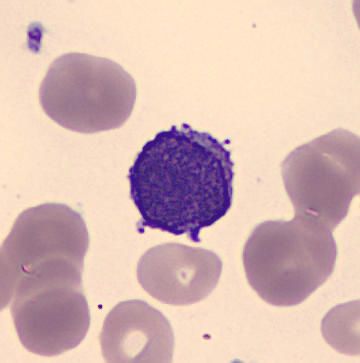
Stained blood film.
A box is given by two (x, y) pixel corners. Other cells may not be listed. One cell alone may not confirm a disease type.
Acute promyelocytic leukemia (AML-M3) cell: (126, 122)-(235, 237)